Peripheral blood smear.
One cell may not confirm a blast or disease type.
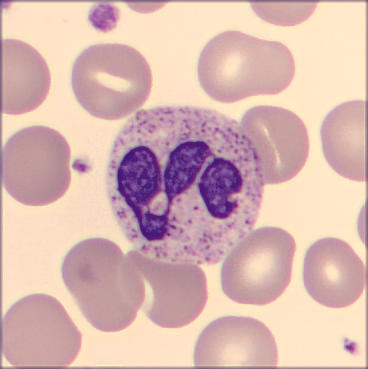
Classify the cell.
This is a neutrophil.